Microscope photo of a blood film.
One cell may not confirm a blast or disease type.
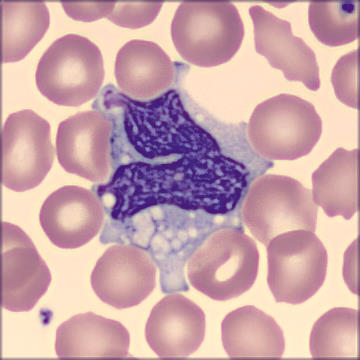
Cell type: monocyte.